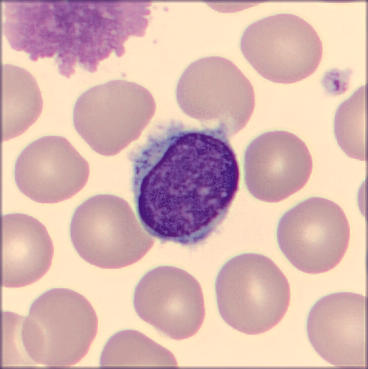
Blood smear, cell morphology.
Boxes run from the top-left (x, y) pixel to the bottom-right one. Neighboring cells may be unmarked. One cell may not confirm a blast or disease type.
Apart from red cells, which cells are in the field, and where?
Lysed cell: (0, 0) to (164, 70)
Chronic lymphocytic leukemia cell: (130, 120) to (240, 246)